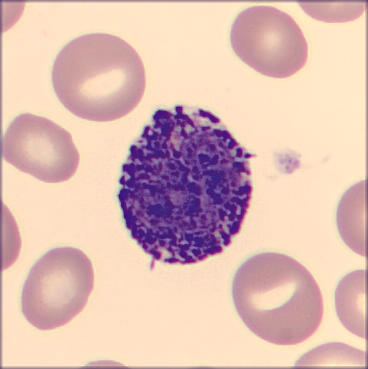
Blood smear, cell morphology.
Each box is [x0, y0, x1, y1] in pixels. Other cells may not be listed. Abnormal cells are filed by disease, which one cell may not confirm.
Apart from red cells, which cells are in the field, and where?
Basophil: [114, 104, 254, 267]